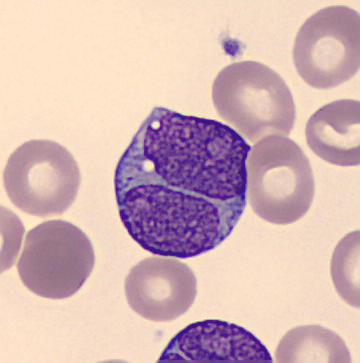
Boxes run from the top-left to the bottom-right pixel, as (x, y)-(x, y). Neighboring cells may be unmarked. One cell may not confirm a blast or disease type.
Stained blood film.
Myeloblast: (111, 106)-(251, 259)